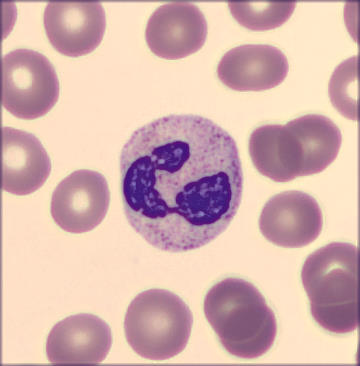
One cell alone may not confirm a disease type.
Peripheral blood smear.
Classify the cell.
This is a neutrophil.